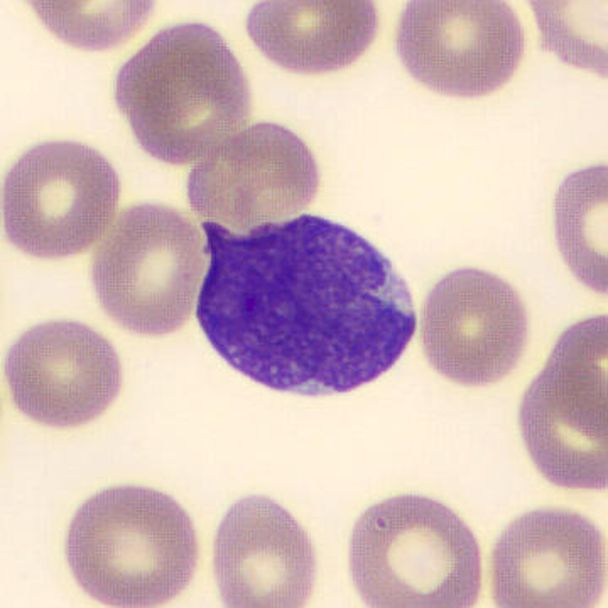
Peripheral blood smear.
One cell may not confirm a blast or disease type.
Undifferentiated blast.